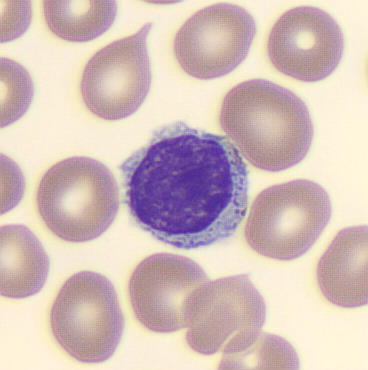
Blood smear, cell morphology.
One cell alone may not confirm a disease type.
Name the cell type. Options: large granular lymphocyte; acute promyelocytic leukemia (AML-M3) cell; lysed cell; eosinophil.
The cell is a large granular lymphocyte.